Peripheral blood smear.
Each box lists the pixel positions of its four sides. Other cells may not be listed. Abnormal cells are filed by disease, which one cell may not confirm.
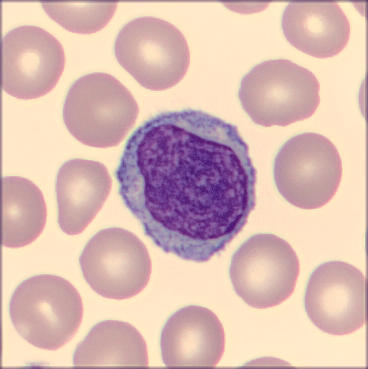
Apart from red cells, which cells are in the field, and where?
Chronic lymphocytic leukemia cell: left=115, top=107, right=258, bottom=263